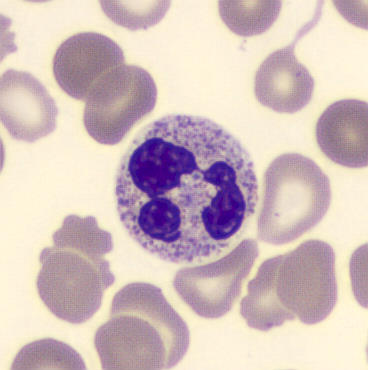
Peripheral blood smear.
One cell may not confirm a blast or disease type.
Neutrophil.